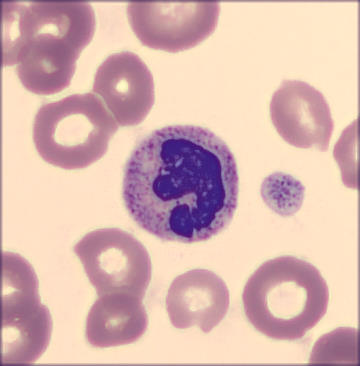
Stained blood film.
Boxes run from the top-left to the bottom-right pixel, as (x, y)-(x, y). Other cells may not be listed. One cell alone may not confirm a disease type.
Neutrophil: (121, 123)-(240, 245)